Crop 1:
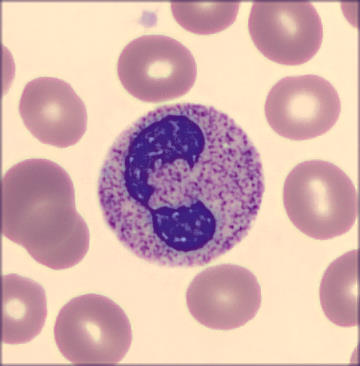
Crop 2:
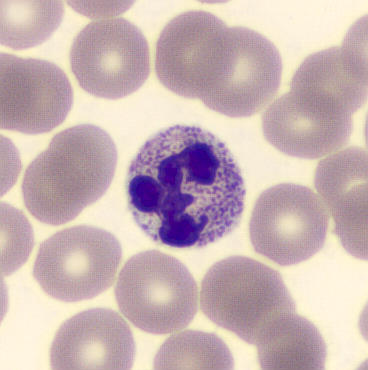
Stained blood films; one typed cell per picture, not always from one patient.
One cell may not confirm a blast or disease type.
Crop 1: neutrophil
Crop 2: neutrophil